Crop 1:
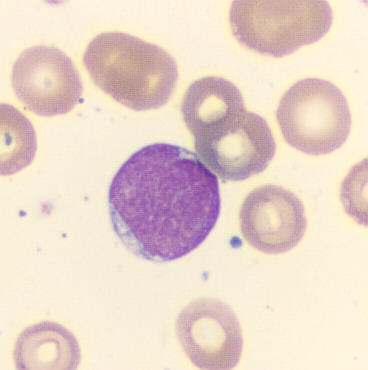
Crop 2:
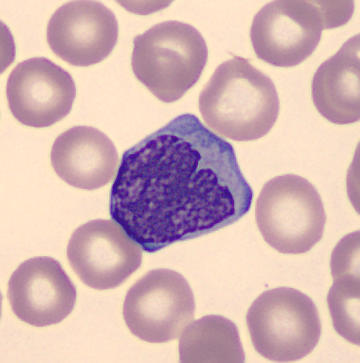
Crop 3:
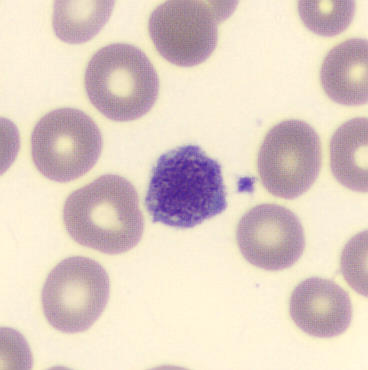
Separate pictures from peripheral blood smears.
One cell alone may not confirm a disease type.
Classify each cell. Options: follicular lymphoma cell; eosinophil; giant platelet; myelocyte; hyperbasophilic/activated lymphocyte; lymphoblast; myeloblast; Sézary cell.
Crop 1: lymphoblast
Crop 2: hyperbasophilic/activated lymphocyte
Crop 3: giant platelet